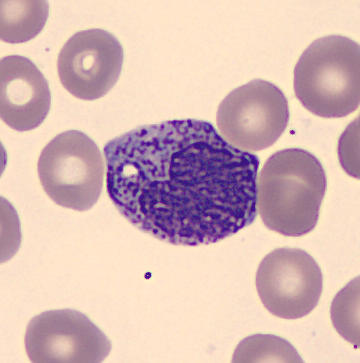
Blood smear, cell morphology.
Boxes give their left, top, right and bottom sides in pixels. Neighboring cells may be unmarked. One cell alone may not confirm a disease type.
Myelocyte: left=101, top=116, right=259, bottom=249